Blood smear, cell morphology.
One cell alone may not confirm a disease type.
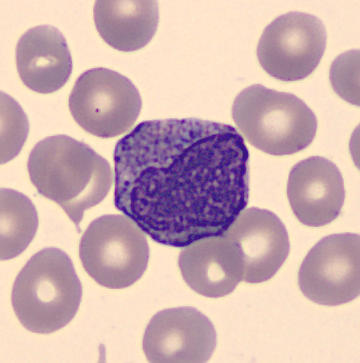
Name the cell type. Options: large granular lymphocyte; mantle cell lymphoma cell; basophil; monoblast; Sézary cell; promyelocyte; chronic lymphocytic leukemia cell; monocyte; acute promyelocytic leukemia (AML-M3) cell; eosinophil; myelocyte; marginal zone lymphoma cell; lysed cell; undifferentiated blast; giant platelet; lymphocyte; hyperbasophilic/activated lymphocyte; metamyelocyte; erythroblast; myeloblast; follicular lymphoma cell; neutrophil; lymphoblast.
The cell is a myelocyte.